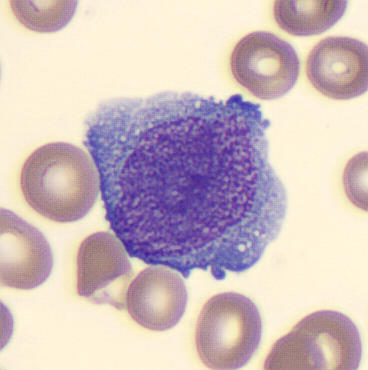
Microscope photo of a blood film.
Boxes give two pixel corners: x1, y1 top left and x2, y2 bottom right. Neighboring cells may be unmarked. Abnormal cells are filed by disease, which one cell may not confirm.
Monoblast: x1=82 y1=86 x2=291 y2=278